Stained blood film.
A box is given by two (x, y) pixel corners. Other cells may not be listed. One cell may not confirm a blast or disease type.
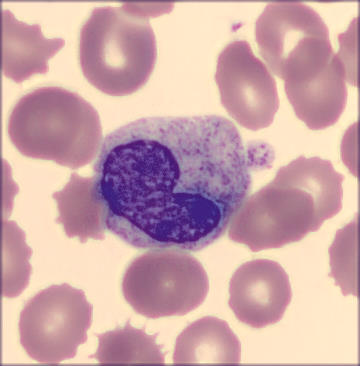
Metamyelocyte: (92, 113)-(251, 253)